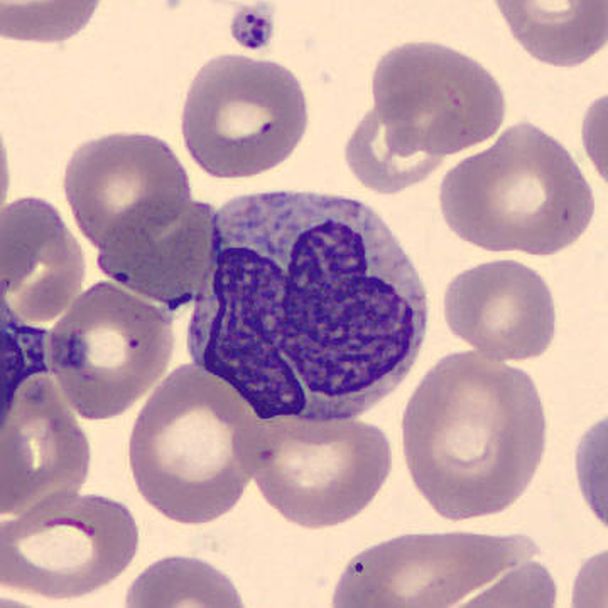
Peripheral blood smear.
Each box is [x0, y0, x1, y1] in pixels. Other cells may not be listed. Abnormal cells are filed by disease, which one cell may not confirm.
Monocyte: [188, 190, 431, 428]